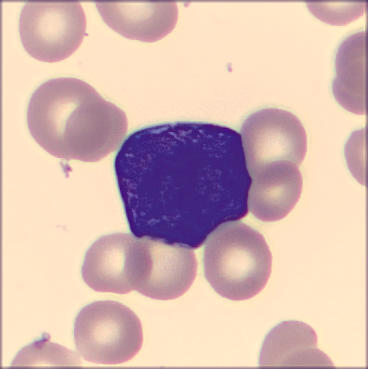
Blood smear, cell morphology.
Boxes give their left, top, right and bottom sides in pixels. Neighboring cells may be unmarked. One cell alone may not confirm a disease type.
Lymphoblast: left=111, top=117, right=251, bottom=249